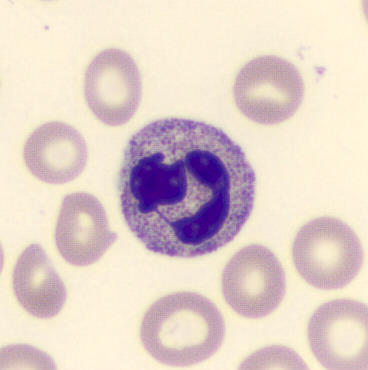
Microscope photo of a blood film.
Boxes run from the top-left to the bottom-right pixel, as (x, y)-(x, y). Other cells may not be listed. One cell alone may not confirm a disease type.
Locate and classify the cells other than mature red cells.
Neutrophil: (114, 114)-(260, 262)